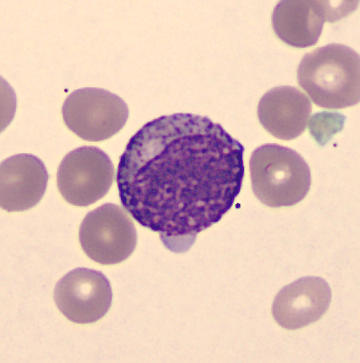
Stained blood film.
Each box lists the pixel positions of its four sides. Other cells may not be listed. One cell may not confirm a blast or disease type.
left=115, top=108, right=247, bottom=253: myelocyte